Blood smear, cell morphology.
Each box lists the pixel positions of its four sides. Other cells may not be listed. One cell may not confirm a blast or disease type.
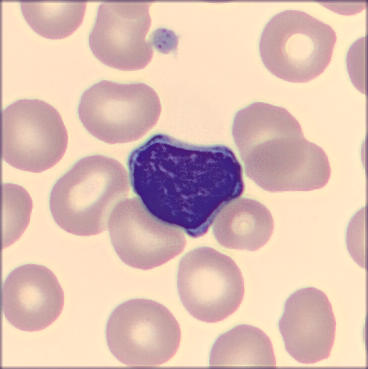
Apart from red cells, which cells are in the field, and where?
Chronic lymphocytic leukemia cell: left=127, top=130, right=243, bottom=236